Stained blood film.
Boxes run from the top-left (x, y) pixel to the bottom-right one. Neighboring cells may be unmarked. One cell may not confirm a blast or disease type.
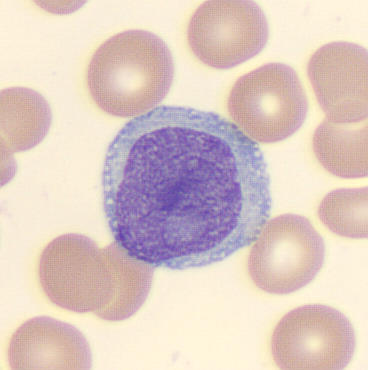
Mantle cell lymphoma cell: (97, 102) to (274, 273)